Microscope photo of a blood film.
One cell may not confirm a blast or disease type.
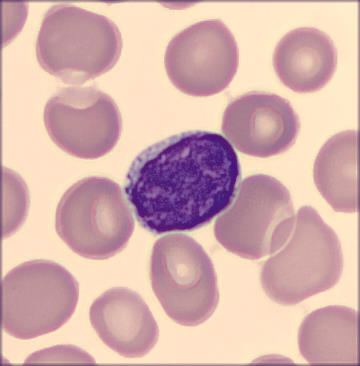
Cell type: chronic lymphocytic leukemia cell.